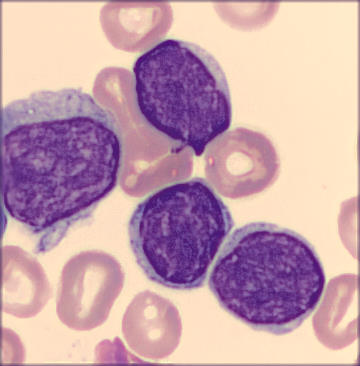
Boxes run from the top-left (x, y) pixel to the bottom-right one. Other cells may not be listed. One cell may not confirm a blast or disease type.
Stained blood film.
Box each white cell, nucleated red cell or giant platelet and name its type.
Chronic lymphocytic leukemia cell: (0, 86) to (124, 251)
Chronic lymphocytic leukemia cell: (128, 178) to (232, 290)
Chronic lymphocytic leukemia cell: (130, 37) to (232, 155)
Chronic lymphocytic leukemia cell: (209, 220) to (325, 336)
4 cells are marked: chronic lymphocytic leukemia cell (4).